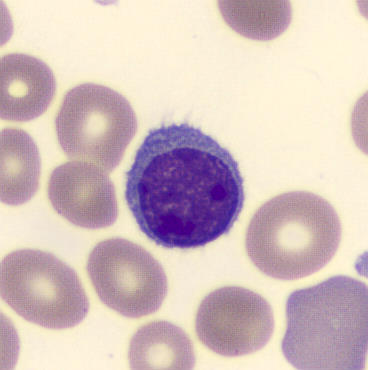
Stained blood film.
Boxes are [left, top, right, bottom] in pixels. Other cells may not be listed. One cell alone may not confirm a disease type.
[123, 121, 247, 250]: lymphocyte